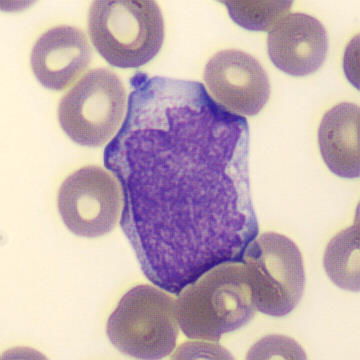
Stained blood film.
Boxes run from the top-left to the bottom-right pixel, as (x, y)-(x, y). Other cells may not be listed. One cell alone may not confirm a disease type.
(102, 67)-(263, 296): acute promyelocytic leukemia (AML-M3) cell